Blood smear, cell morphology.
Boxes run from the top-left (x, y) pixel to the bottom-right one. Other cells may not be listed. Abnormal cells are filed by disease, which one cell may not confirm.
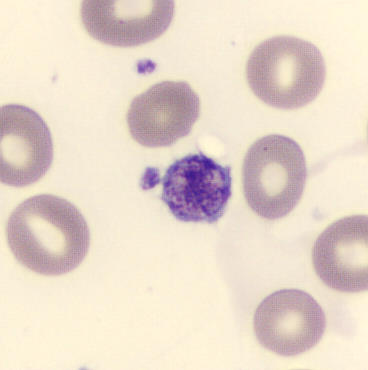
(150, 149) to (232, 221): giant platelet